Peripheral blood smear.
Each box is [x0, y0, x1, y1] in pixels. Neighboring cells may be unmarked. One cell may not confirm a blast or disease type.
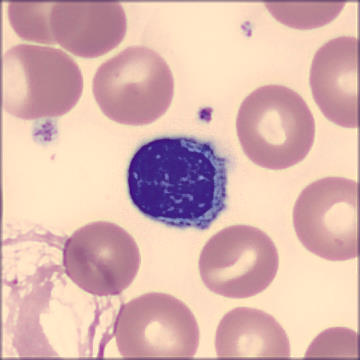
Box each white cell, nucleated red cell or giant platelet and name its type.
Chronic lymphocytic leukemia cell: [125, 133, 230, 232]